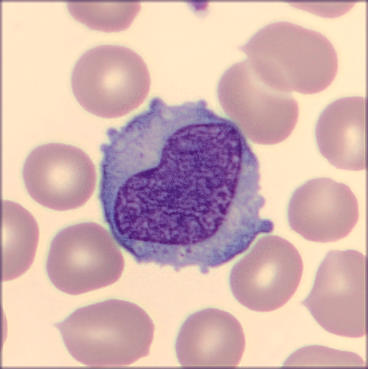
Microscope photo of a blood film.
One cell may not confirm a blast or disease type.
Hyperbasophilic/activated lymphocyte.